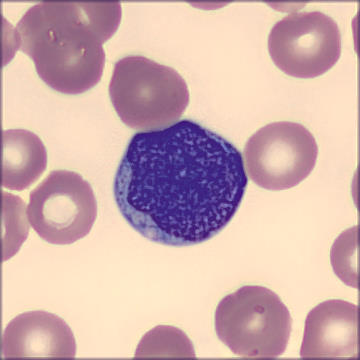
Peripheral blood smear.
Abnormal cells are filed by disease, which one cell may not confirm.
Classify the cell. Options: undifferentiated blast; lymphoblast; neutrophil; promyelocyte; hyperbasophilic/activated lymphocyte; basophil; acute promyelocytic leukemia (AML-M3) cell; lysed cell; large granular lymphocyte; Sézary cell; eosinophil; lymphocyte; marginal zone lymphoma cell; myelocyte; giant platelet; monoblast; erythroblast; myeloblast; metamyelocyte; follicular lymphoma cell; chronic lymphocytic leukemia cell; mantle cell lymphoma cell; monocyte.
The cell is a myeloblast.